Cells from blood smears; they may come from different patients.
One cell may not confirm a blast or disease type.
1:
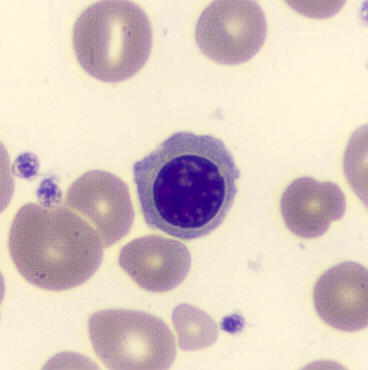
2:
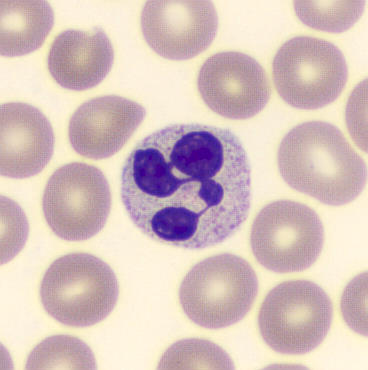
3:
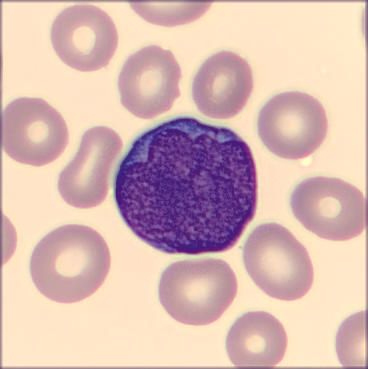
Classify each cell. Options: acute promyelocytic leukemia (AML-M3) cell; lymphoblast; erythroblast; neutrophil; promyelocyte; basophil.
1: erythroblast
2: neutrophil
3: lymphoblast